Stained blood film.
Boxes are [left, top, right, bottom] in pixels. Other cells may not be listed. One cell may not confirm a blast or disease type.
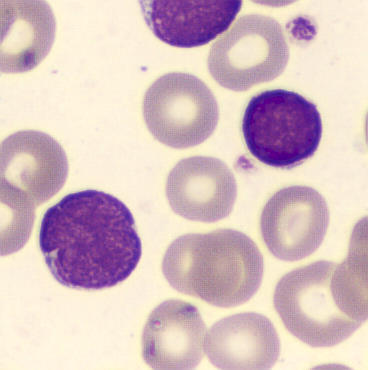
[37, 186, 143, 291]: mantle cell lymphoma cell
[213, 75, 305, 174]: lymphocyte